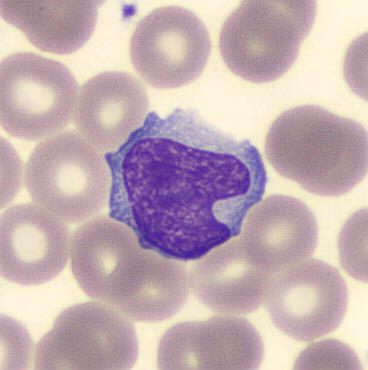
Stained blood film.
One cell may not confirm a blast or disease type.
Hyperbasophilic/activated lymphocyte.